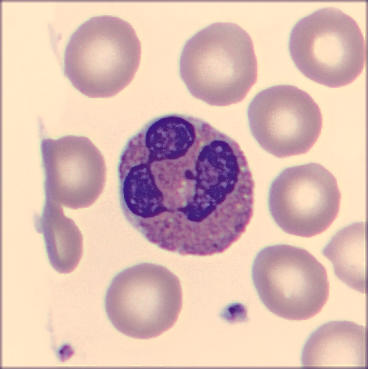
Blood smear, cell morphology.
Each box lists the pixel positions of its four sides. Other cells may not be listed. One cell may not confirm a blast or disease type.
Eosinophil: left=115, top=112, right=256, bottom=259